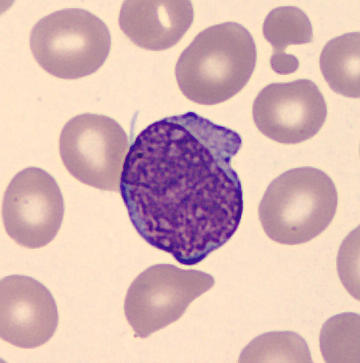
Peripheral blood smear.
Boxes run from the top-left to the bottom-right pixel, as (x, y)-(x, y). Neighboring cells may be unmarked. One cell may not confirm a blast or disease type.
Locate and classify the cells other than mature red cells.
Lymphoblast: (118, 111)-(245, 265)